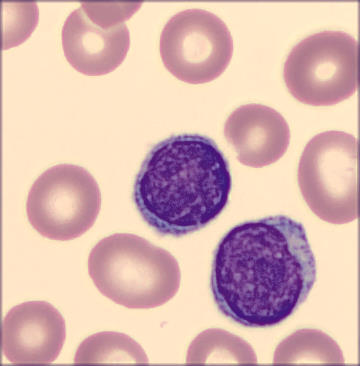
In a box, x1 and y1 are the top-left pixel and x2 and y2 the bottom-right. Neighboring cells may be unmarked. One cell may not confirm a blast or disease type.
Microscope photo of a blood film.
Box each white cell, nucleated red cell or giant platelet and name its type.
Chronic lymphocytic leukemia cell: x1=131 y1=132 x2=232 y2=237
Chronic lymphocytic leukemia cell: x1=209 y1=212 x2=316 y2=328